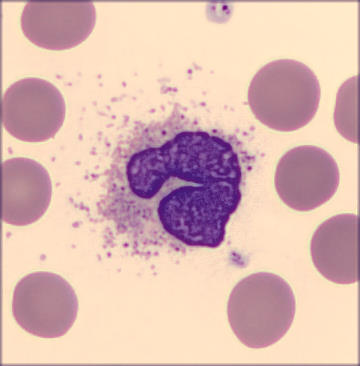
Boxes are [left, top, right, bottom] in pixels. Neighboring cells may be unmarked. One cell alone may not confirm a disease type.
Microscope photo of a blood film.
[101, 114, 249, 252]: lysed cell